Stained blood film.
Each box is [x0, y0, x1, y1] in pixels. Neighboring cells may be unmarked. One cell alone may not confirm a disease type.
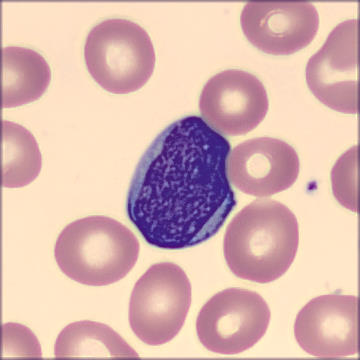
Undifferentiated blast: [124, 114, 238, 252]